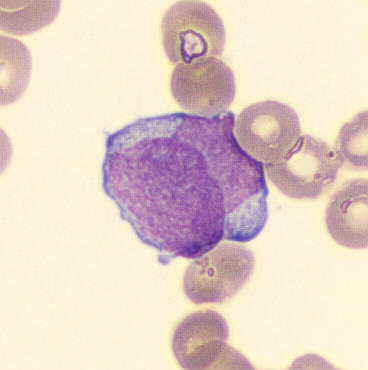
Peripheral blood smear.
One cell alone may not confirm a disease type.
Cell type: acute promyelocytic leukemia (AML-M3) cell.